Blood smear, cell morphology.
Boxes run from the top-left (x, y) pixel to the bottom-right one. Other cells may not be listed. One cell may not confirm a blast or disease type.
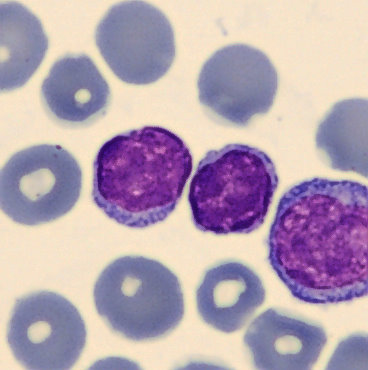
3 cells are marked: chronic lymphocytic leukemia cell (3).
Chronic lymphocytic leukemia cell: (89, 123) to (193, 230)
Chronic lymphocytic leukemia cell: (186, 139) to (280, 237)
Chronic lymphocytic leukemia cell: (264, 174) to (368, 307)